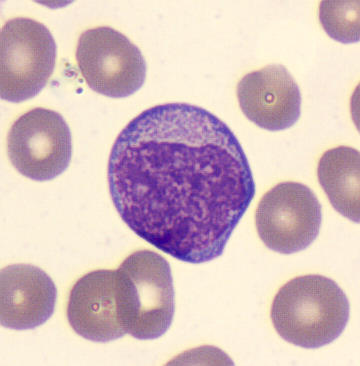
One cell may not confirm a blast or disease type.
Microscope photo of a blood film.
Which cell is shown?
Mantle cell lymphoma cell.